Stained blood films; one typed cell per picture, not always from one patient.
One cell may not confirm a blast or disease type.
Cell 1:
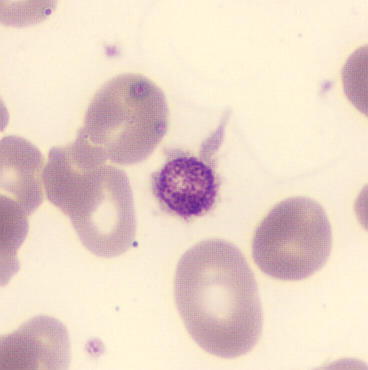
Giant platelet.
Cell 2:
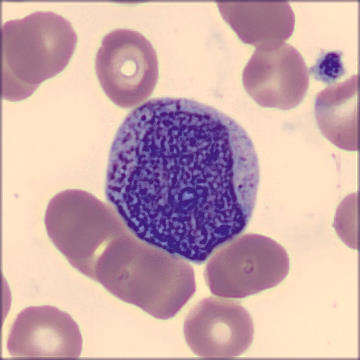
Acute promyelocytic leukemia (AML-M3) cell.
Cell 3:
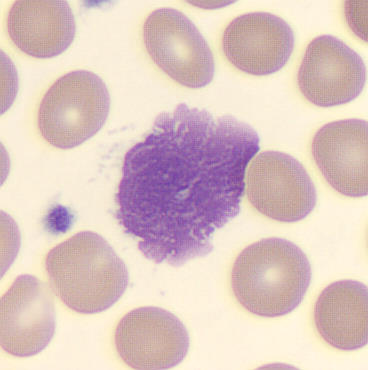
Lysed cell.
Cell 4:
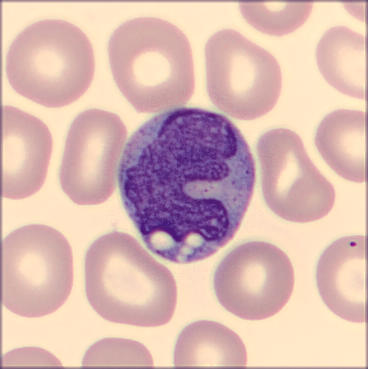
Monocyte.
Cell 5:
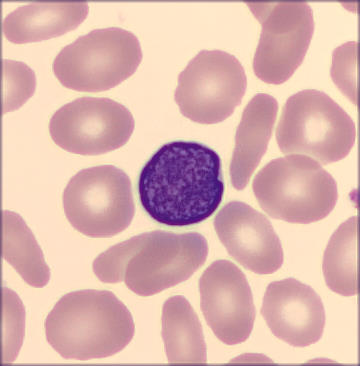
Lymphoblast.
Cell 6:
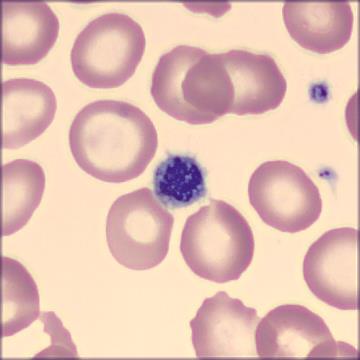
Giant platelet.
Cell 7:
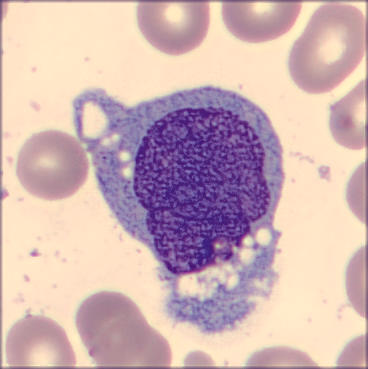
Monoblast.
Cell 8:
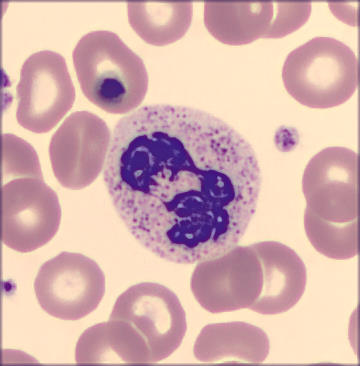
Neutrophil.